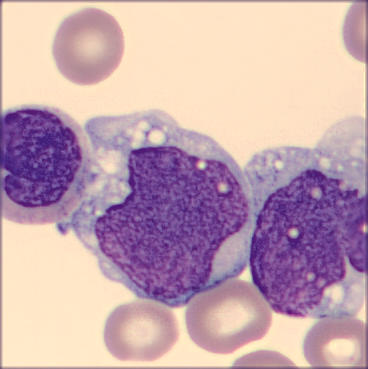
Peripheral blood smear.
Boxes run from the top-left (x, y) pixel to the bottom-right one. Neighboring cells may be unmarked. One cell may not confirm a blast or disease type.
Monoblast: (70, 110) to (249, 305)
Monoblast: (241, 97) to (355, 336)